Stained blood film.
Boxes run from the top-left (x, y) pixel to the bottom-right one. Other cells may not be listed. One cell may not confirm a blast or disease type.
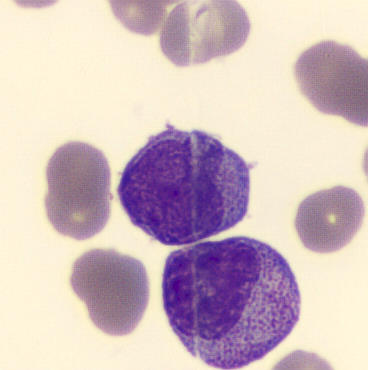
Acute promyelocytic leukemia (AML-M3) cell: (116, 123) to (254, 249)
Acute promyelocytic leukemia (AML-M3) cell: (159, 233) to (303, 370)